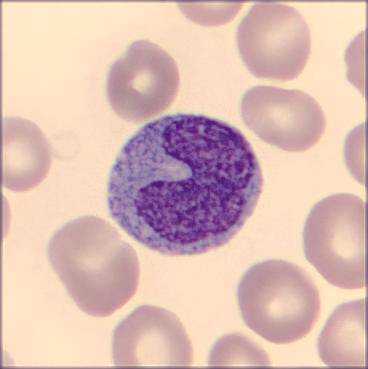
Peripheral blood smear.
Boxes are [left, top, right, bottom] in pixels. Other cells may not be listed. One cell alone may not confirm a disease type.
Monocyte: [105, 109, 263, 257]